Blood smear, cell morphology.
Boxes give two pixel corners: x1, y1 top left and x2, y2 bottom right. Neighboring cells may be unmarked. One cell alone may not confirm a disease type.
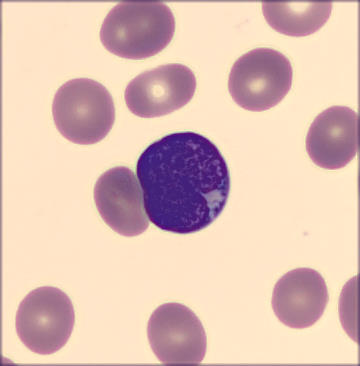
x1=136 y1=128 x2=231 y2=234: follicular lymphoma cell